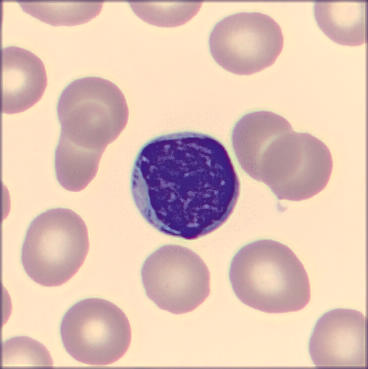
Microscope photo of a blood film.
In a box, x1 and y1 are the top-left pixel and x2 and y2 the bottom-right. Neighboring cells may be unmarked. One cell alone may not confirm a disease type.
Chronic lymphocytic leukemia cell: x1=128 y1=128 x2=240 y2=240